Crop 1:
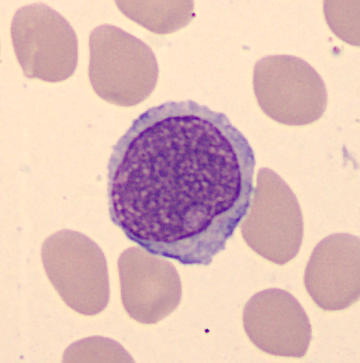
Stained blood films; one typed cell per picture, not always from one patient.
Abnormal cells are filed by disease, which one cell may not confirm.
Mantle cell lymphoma cell.
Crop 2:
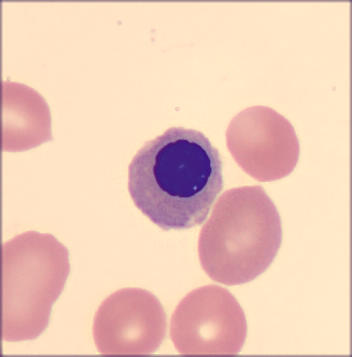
Erythroblast.